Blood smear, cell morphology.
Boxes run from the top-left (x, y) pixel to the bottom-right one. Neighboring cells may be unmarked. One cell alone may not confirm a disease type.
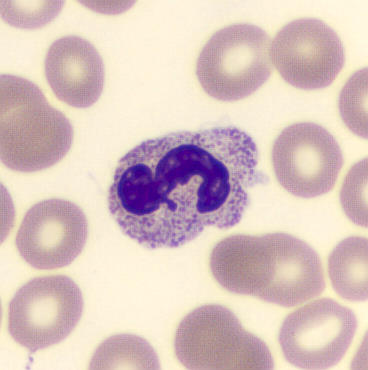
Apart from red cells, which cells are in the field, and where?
Neutrophil: (106, 123) to (260, 252)